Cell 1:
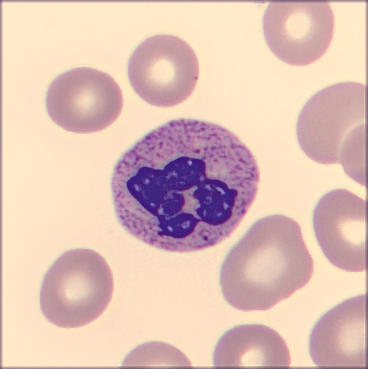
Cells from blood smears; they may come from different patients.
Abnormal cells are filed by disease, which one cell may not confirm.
Neutrophil.
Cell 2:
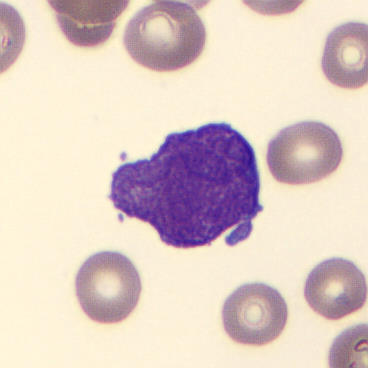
Acute promyelocytic leukemia (AML-M3) cell.